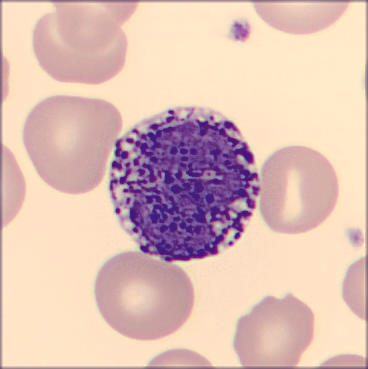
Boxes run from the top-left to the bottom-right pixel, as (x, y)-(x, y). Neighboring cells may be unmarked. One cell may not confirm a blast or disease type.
Peripheral blood smear.
(105, 103)-(259, 263): basophil